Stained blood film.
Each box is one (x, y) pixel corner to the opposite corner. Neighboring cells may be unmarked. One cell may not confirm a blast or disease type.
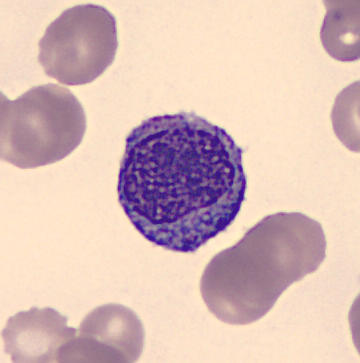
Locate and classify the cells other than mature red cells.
Myelocyte: (114, 107) to (249, 254)